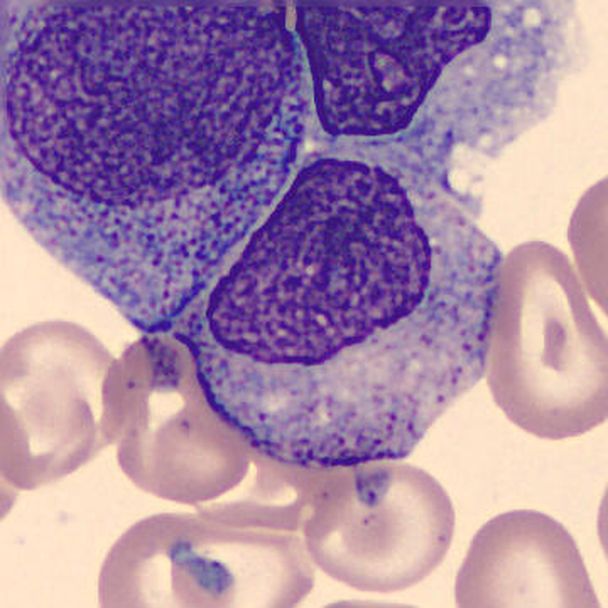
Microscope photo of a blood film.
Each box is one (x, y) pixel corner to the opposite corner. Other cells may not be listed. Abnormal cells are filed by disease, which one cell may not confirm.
Promyelocyte: (8, 0) to (296, 368)
Promyelocyte: (124, 165) to (516, 477)